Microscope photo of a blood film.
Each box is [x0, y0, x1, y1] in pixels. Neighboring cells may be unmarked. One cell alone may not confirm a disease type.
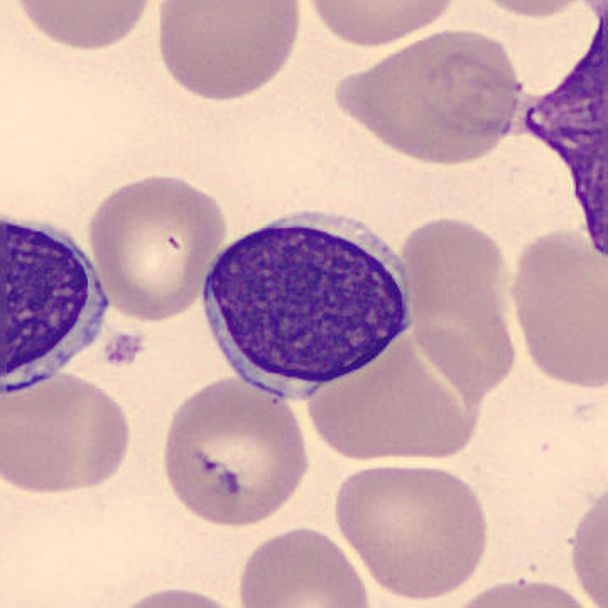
Marginal zone lymphoma cell: [204, 209, 409, 399]